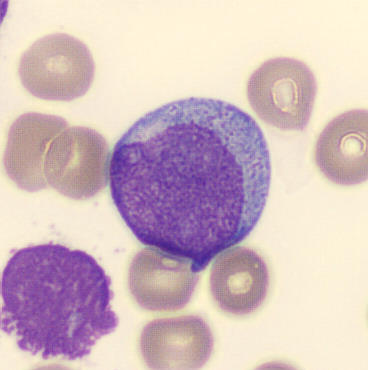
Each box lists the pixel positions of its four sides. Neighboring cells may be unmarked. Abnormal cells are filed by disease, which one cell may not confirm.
Blood smear, cell morphology.
left=3, top=239, right=131, bottom=345: lysed cell
left=104, top=93, right=275, bottom=272: monoblast